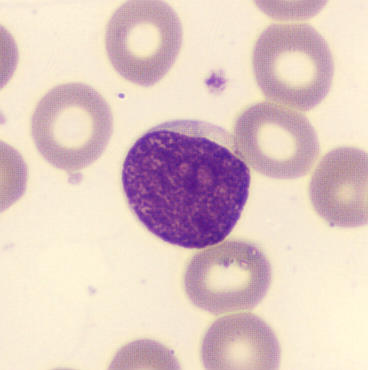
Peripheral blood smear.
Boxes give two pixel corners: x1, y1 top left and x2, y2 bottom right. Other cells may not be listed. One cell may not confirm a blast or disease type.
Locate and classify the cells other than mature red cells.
Myeloblast: x1=119 y1=117 x2=252 y2=250